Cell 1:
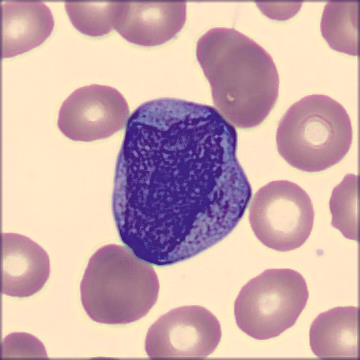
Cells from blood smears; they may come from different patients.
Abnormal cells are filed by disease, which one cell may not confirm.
Acute promyelocytic leukemia (AML-M3) cell.
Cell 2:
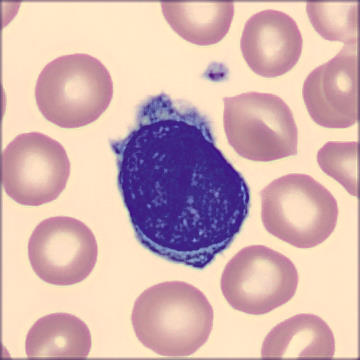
Sézary cell.